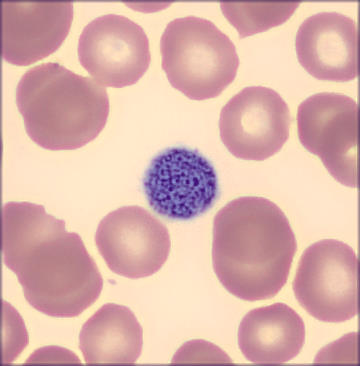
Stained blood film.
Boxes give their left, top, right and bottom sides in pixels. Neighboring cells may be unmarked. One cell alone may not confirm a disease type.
left=139, top=142, right=219, bottom=220: giant platelet